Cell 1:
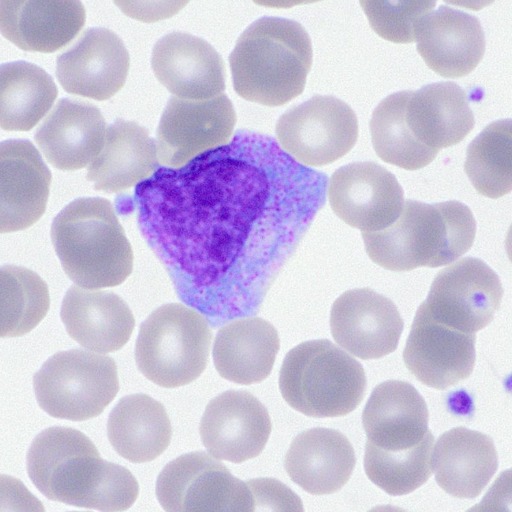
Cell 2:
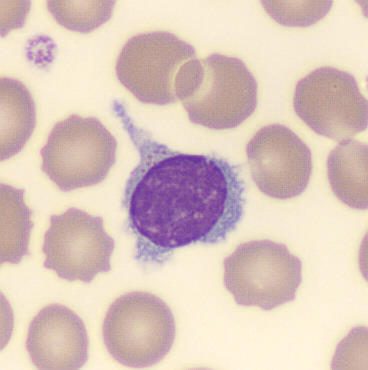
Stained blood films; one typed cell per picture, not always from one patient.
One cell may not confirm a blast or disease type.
Cell 1: promyelocyte
Cell 2: large granular lymphocyte